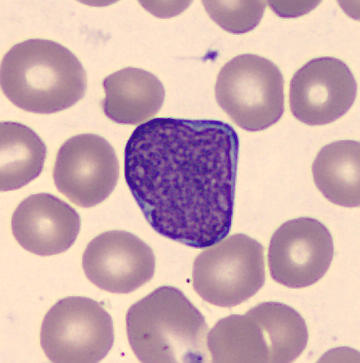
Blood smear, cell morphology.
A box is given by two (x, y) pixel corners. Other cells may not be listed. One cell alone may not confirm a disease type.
(121, 115)-(241, 249): lymphoblast